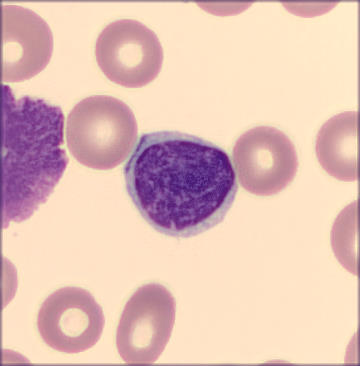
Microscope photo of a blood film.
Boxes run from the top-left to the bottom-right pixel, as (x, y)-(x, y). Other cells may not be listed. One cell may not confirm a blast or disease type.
Chronic lymphocytic leukemia cell: (0, 90)-(76, 220)
Chronic lymphocytic leukemia cell: (124, 128)-(237, 238)